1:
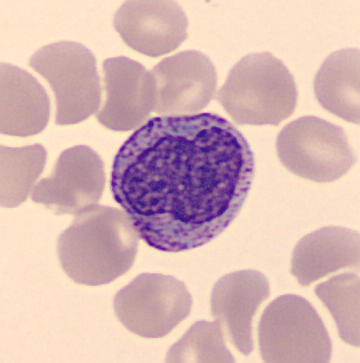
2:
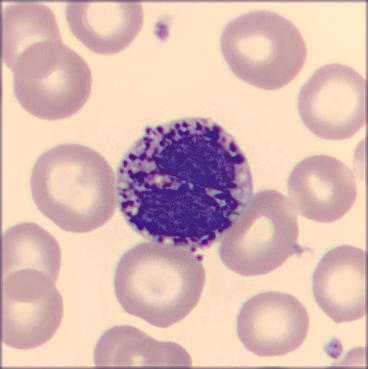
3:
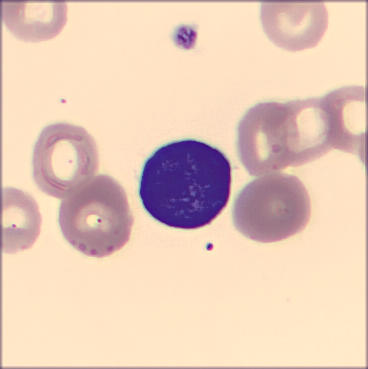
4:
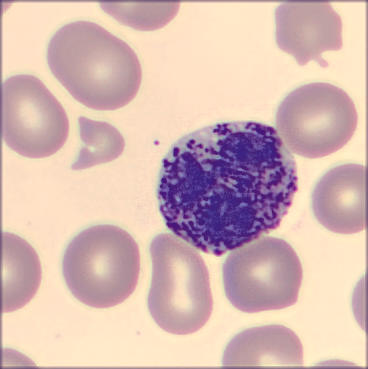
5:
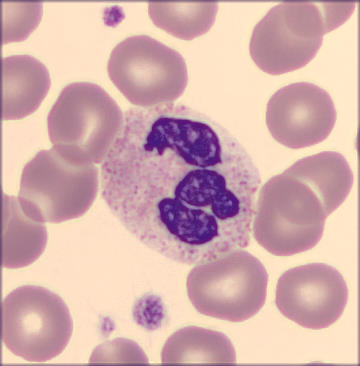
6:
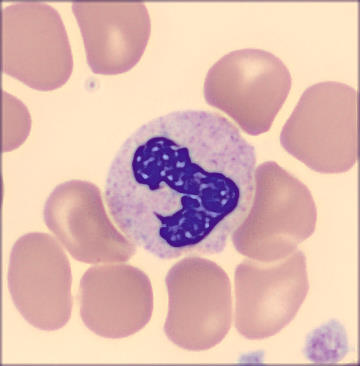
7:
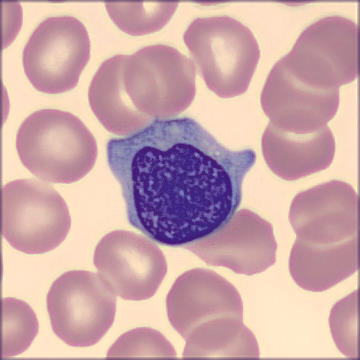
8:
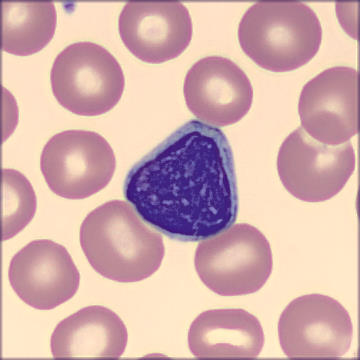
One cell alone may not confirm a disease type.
Cells from blood smears; they may come from different patients.
1: metamyelocyte
2: basophil
3: lymphoblast
4: basophil
5: neutrophil
6: neutrophil
7: large granular lymphocyte
8: chronic lymphocytic leukemia cell